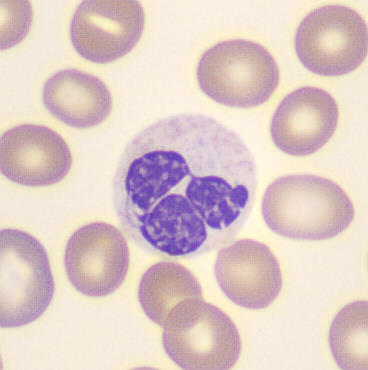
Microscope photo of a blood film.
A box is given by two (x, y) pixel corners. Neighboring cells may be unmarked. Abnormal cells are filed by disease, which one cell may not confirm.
(110, 112)-(260, 261): neutrophil